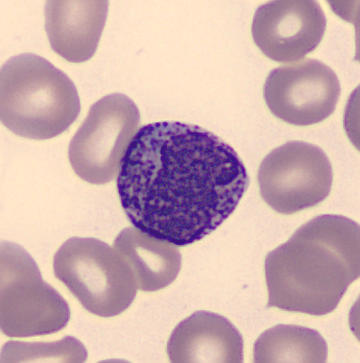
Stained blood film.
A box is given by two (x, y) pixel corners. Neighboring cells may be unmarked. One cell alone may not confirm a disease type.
(114, 117)-(250, 247): myelocyte